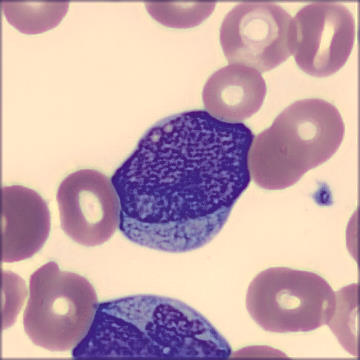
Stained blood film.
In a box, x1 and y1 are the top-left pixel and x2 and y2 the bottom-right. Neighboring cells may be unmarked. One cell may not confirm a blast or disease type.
Myeloblast: x1=110 y1=107 x2=255 y2=255